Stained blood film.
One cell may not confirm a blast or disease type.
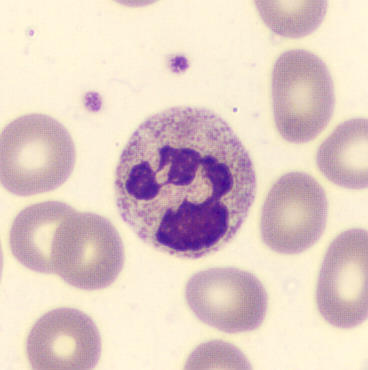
The cell is a neutrophil.